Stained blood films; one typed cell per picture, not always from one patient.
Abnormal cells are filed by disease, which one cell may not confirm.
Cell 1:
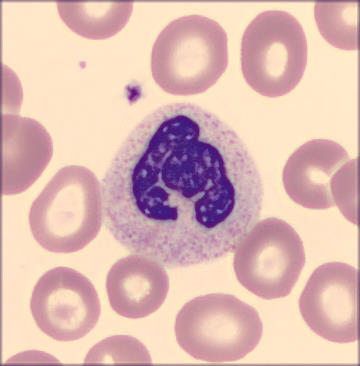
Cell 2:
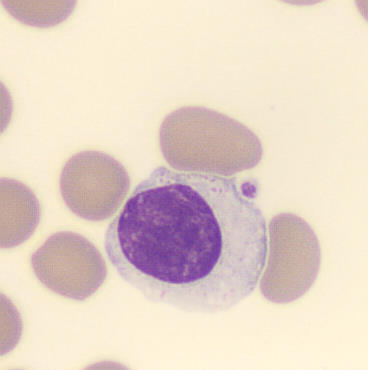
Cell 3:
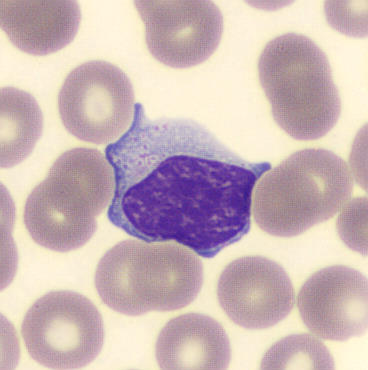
Cell 1: neutrophil
Cell 2: large granular lymphocyte
Cell 3: hyperbasophilic/activated lymphocyte